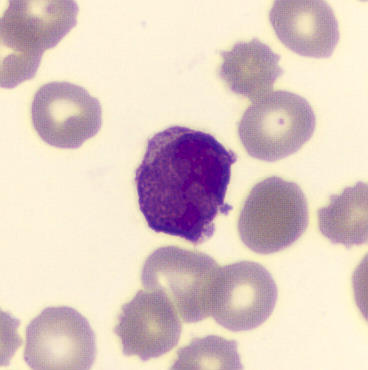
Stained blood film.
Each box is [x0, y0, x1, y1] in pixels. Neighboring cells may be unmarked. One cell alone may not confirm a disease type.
[133, 122, 235, 243]: acute promyelocytic leukemia (AML-M3) cell